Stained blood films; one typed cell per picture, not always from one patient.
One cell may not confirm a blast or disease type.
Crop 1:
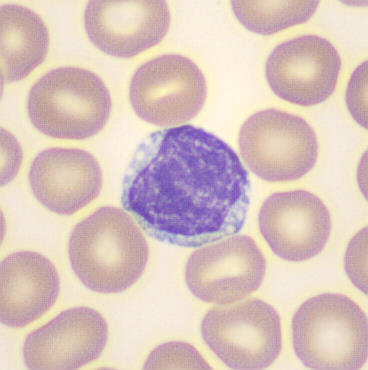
Chronic lymphocytic leukemia cell.
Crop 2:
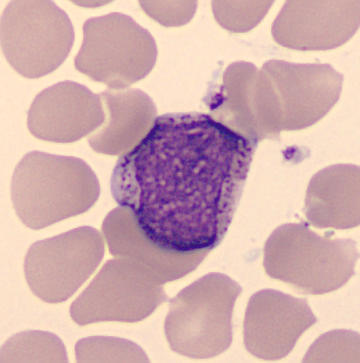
Myelocyte.
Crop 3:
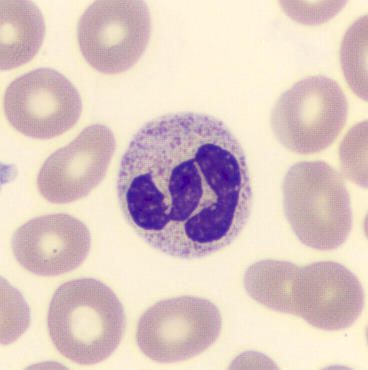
Neutrophil.